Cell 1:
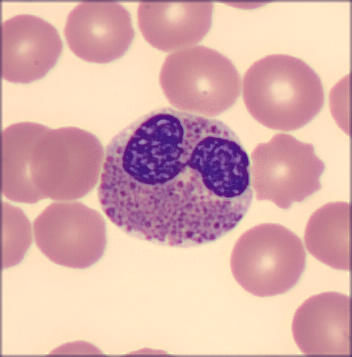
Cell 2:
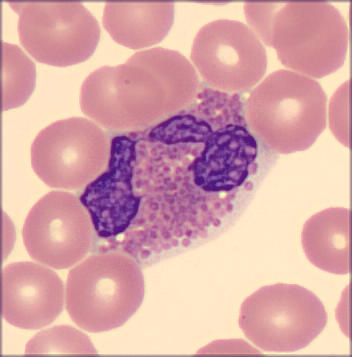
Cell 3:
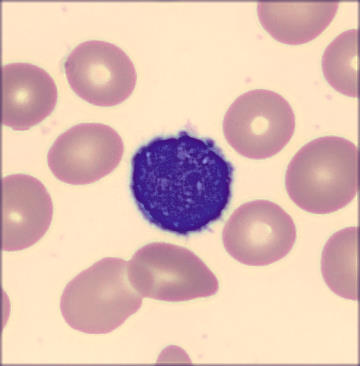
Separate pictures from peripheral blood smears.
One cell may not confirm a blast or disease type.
Cell 1: eosinophil
Cell 2: eosinophil
Cell 3: lymphocyte